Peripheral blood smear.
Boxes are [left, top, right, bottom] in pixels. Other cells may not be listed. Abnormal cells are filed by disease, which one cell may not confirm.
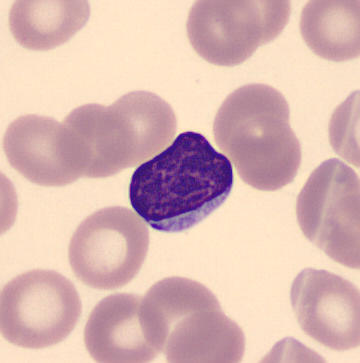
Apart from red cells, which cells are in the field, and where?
Chronic lymphocytic leukemia cell: [127, 130, 234, 234]